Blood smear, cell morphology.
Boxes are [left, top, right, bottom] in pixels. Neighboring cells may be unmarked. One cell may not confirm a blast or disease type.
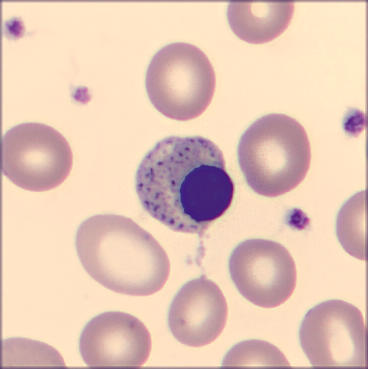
Erythroblast: [134, 133, 232, 234]